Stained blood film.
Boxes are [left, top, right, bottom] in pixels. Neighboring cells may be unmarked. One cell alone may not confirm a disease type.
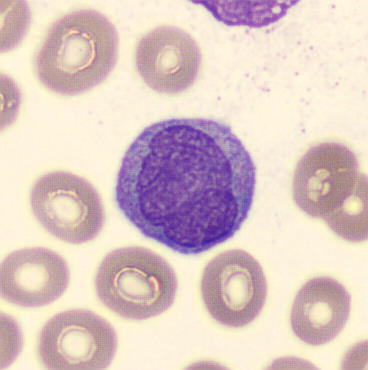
Monoblast: [111, 114, 260, 258]
Lysed cell: [170, 0, 313, 35]